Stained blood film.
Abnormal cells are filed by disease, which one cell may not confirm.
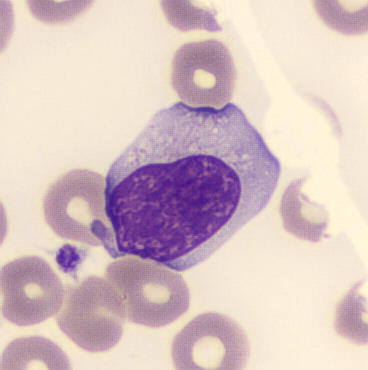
Hyperbasophilic/activated lymphocyte.